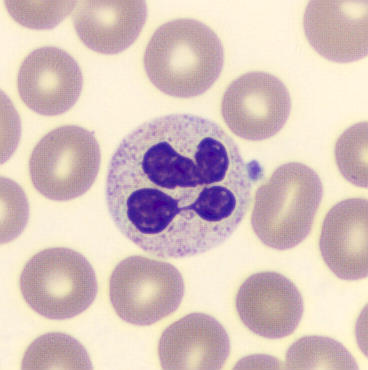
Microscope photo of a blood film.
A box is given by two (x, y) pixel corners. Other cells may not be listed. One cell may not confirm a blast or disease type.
Neutrophil: (103, 109)-(253, 261)